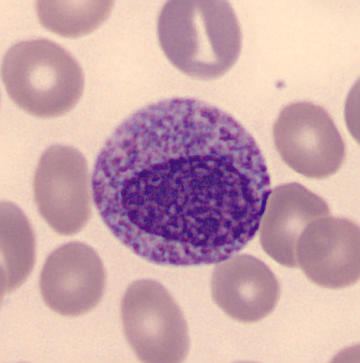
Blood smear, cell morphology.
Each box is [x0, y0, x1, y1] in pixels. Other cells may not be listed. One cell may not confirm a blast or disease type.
Myelocyte: [88, 95, 272, 268]